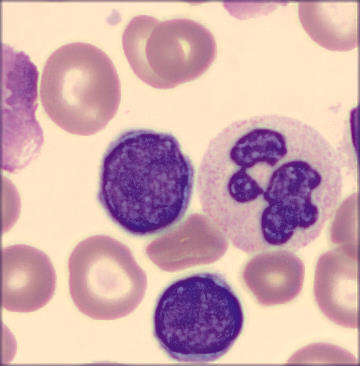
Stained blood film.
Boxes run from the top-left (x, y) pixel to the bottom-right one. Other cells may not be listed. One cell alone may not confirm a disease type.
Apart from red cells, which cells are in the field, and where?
Chronic lymphocytic leukemia cell: (96, 126) to (193, 236)
Chronic lymphocytic leukemia cell: (148, 269) to (247, 360)
Neutrophil: (207, 104) to (335, 241)
3 cells are marked: chronic lymphocytic leukemia cell (2) and neutrophil (1).